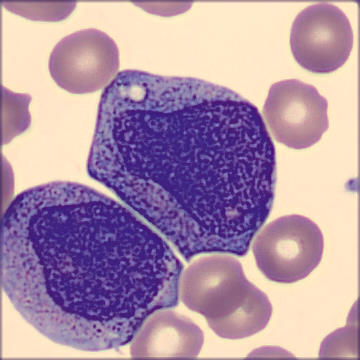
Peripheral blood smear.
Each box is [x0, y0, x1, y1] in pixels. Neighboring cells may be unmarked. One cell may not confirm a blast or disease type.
[1, 177, 184, 354]: acute promyelocytic leukemia (AML-M3) cell
[85, 70, 274, 260]: acute promyelocytic leukemia (AML-M3) cell